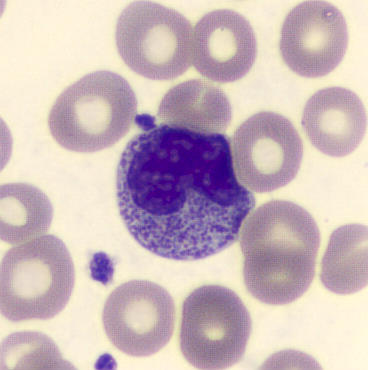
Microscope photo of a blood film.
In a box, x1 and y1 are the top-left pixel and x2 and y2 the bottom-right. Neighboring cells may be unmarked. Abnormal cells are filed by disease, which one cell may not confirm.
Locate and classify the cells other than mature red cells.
Metamyelocyte: x1=112 y1=116 x2=255 y2=264